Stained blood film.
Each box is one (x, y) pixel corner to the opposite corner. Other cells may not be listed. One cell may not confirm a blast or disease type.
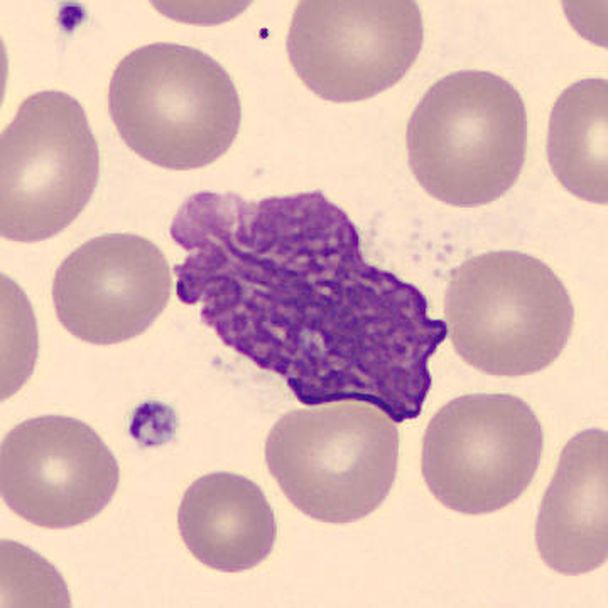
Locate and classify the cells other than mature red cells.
Lysed cell: (166, 189) to (444, 428)